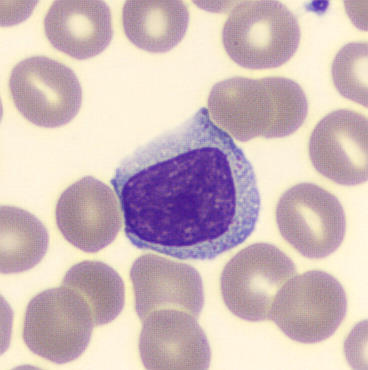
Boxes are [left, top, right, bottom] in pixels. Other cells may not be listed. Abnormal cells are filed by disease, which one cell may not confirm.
Blood smear, cell morphology.
Hyperbasophilic/activated lymphocyte: [110, 110, 263, 263]